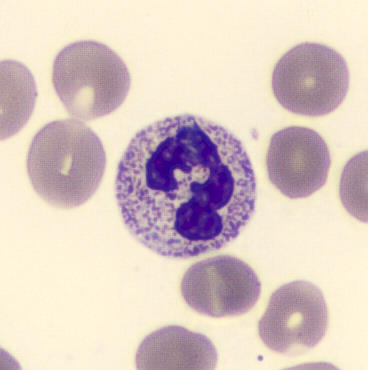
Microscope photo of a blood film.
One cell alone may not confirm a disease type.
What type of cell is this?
Neutrophil.